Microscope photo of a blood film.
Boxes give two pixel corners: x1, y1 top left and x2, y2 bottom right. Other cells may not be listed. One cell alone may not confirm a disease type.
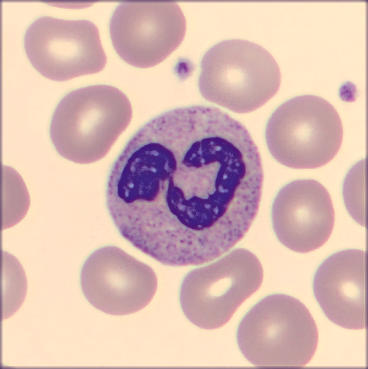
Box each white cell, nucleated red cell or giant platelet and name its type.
Neutrophil: x1=105 y1=105 x2=264 y2=268